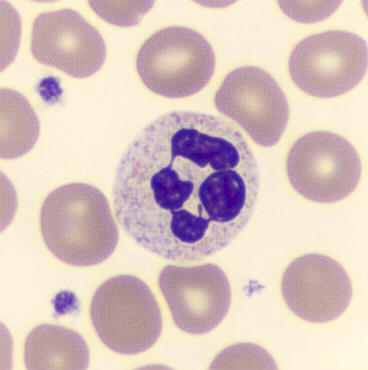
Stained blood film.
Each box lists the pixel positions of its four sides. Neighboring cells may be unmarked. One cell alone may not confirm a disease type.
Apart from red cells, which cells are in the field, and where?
Neutrophil: left=111, top=108, right=261, bottom=263